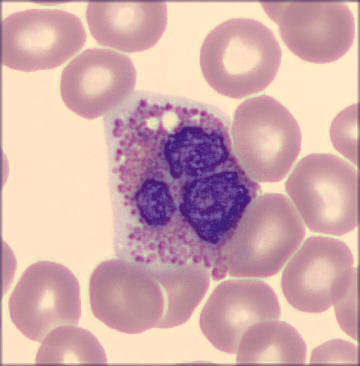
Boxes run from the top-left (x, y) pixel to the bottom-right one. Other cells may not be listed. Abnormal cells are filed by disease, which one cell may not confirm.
Stained blood film.
Eosinophil: (101, 86) to (256, 277)